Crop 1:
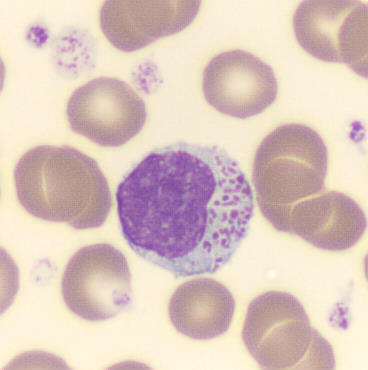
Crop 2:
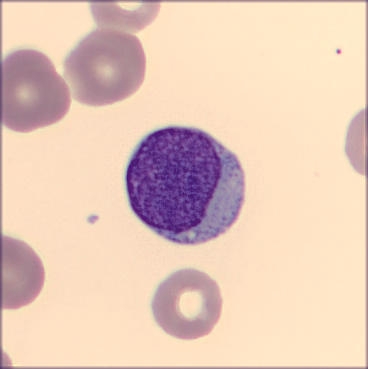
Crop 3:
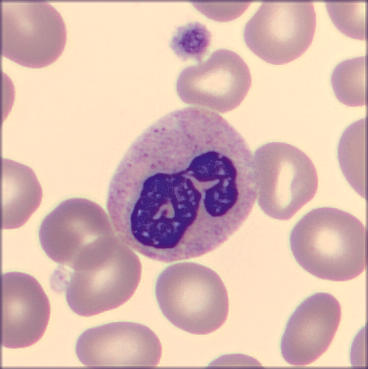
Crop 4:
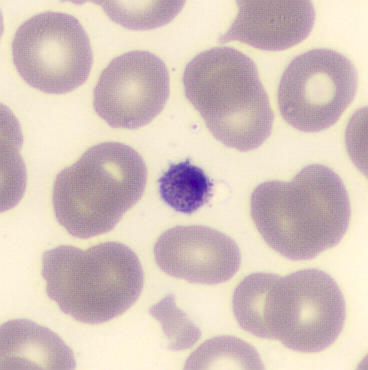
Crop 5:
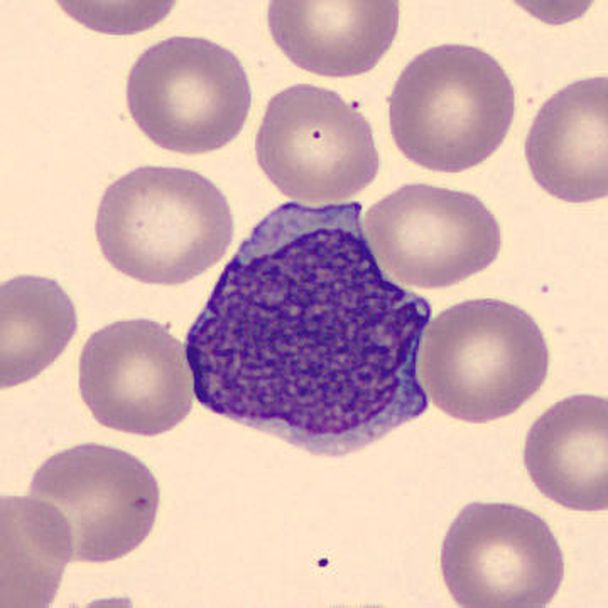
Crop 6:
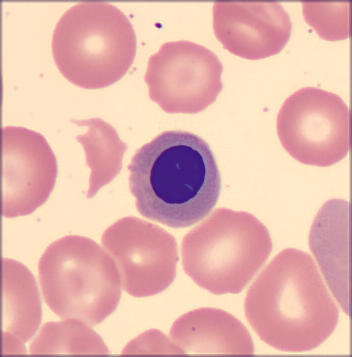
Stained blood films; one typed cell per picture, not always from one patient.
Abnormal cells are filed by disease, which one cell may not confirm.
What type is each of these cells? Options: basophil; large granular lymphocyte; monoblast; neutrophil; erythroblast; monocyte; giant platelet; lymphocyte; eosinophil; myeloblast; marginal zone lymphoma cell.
Crop 1: large granular lymphocyte
Crop 2: lymphocyte
Crop 3: neutrophil
Crop 4: giant platelet
Crop 5: myeloblast
Crop 6: erythroblast